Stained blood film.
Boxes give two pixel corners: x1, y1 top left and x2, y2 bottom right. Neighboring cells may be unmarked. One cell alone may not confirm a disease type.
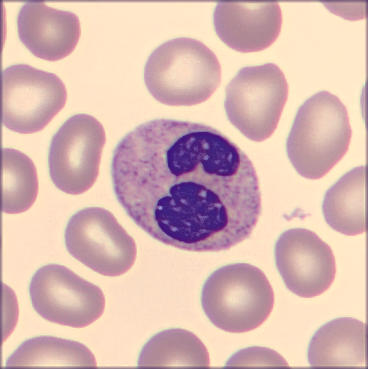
Neutrophil: x1=109 y1=116 x2=262 y2=255